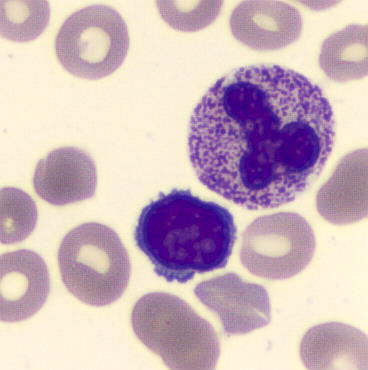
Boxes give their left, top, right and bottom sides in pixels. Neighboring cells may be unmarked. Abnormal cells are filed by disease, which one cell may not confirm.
Stained blood film.
left=133, top=185, right=238, bottom=284: lymphocyte
left=184, top=61, right=337, bottom=212: neutrophil